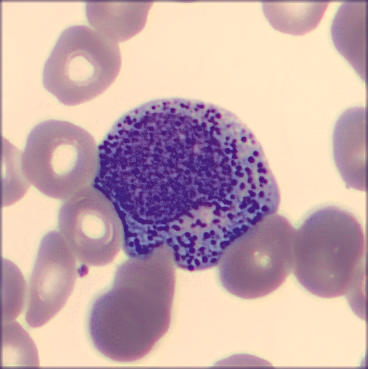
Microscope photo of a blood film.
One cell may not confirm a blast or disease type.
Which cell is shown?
The cell is a promyelocyte.